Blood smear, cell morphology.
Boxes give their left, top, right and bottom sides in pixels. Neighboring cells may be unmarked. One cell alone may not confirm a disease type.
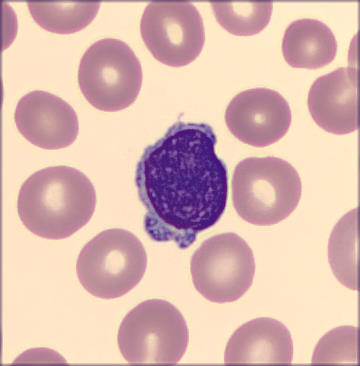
Lymphocyte: left=132, top=119, right=228, bottom=246